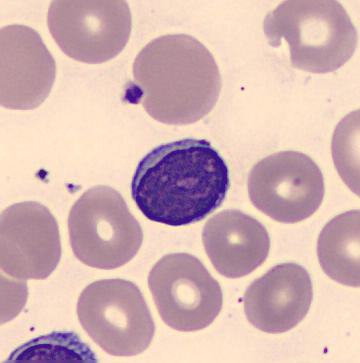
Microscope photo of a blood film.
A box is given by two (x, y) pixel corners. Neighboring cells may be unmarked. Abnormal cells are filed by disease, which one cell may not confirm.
(129, 134)-(228, 226): chronic lymphocytic leukemia cell